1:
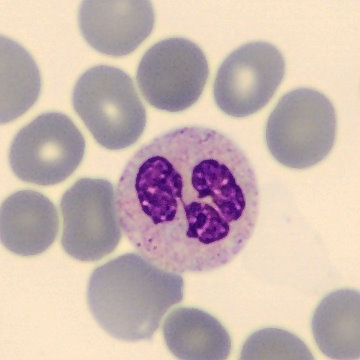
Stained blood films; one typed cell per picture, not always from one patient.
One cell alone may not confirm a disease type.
Neutrophil.
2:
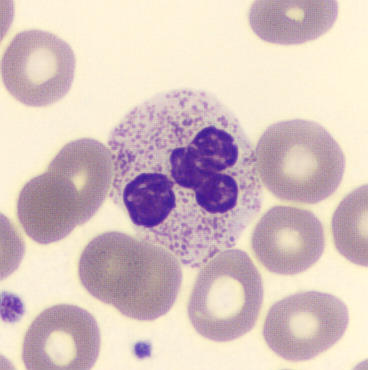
Neutrophil.